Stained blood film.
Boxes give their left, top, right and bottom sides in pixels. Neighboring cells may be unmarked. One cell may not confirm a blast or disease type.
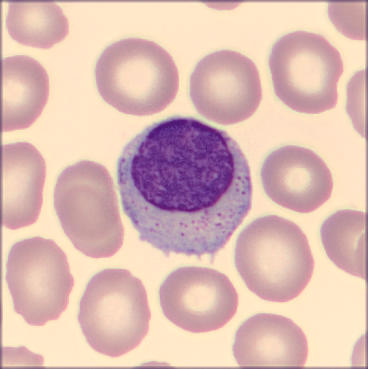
left=112, top=116, right=253, bottom=260: large granular lymphocyte